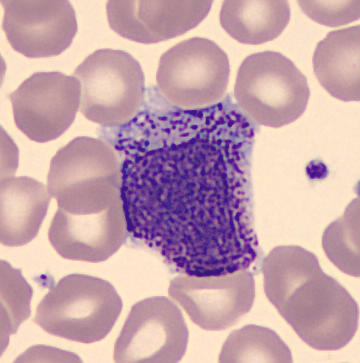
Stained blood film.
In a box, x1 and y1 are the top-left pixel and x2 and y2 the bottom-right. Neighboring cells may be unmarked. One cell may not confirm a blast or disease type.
Promyelocyte: x1=107 y1=86 x2=260 y2=282